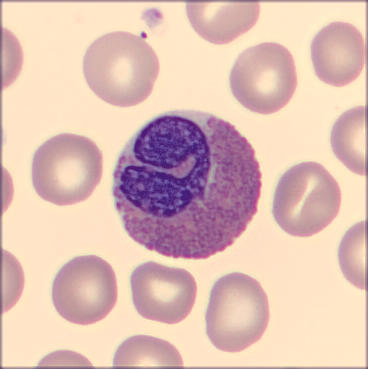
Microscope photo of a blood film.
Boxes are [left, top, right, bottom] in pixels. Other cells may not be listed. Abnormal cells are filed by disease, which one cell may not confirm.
Eosinophil: [109, 108, 263, 260]